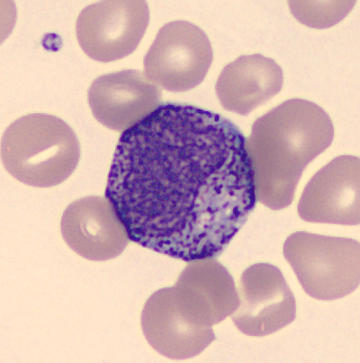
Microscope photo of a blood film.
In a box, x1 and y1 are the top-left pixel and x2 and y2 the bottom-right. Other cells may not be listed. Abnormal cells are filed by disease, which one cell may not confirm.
x1=103 y1=101 x2=257 y2=262: promyelocyte